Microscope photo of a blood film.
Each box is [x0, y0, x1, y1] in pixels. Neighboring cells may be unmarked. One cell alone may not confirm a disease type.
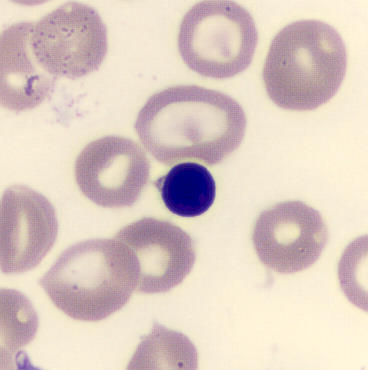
Erythroblast: [154, 161, 219, 218]